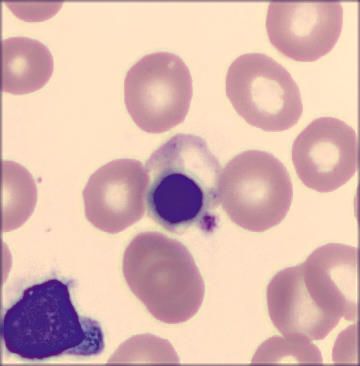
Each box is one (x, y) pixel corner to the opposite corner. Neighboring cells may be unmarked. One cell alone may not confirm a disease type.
Peripheral blood smear.
Lymphocyte: (0, 273) to (100, 364)
Erythroblast: (145, 132) to (220, 231)